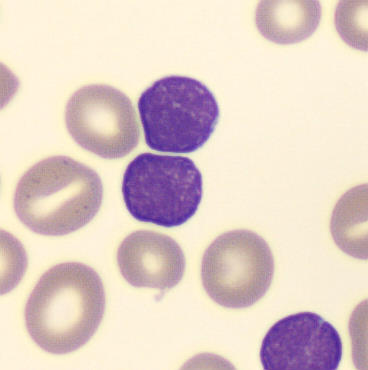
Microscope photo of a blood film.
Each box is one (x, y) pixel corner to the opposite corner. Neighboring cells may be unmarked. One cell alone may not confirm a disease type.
(118, 152) to (205, 228): follicular lymphoma cell
(135, 72) to (223, 153): follicular lymphoma cell